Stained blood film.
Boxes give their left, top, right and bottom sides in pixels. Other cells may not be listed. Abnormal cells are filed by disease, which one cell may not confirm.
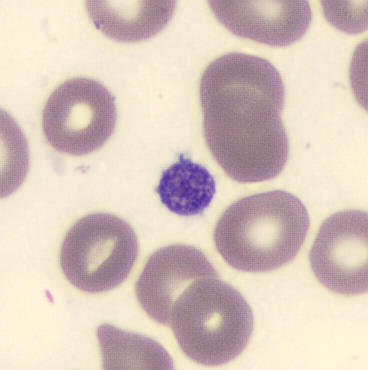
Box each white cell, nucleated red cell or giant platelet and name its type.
Giant platelet: left=149, top=147, right=234, bottom=222